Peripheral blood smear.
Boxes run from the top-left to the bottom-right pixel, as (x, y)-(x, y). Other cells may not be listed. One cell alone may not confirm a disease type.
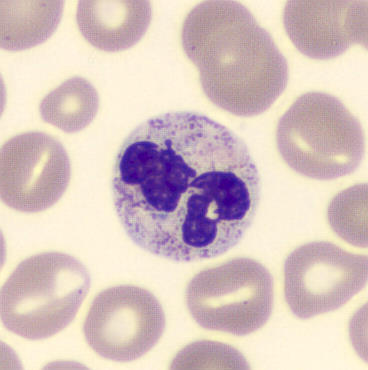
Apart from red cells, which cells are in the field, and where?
Neutrophil: (109, 108)-(263, 265)